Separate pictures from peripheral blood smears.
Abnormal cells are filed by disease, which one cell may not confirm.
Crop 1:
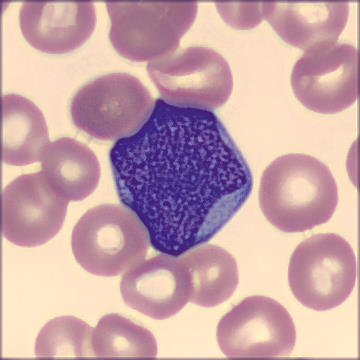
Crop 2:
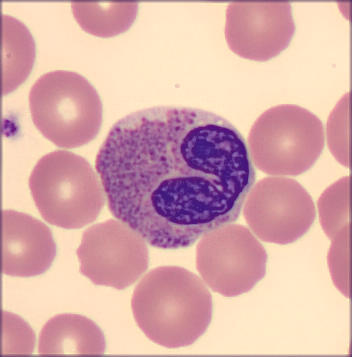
Crop 1: myeloblast
Crop 2: eosinophil